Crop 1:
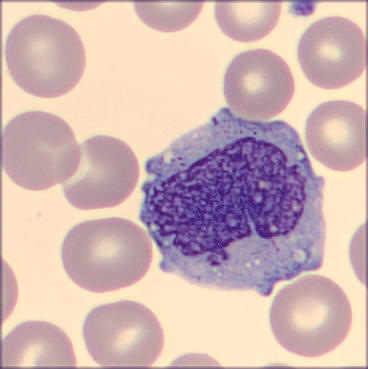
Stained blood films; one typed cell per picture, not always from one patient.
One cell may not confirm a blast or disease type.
Monocyte.
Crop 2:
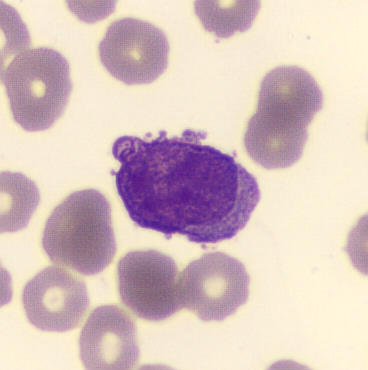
Acute promyelocytic leukemia (AML-M3) cell.